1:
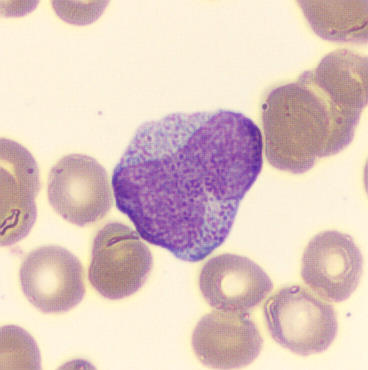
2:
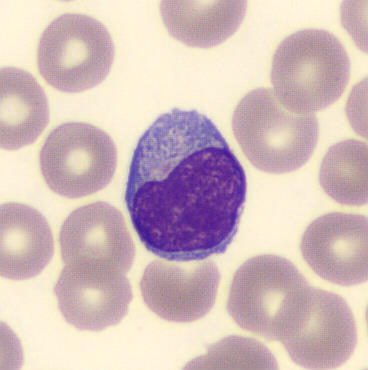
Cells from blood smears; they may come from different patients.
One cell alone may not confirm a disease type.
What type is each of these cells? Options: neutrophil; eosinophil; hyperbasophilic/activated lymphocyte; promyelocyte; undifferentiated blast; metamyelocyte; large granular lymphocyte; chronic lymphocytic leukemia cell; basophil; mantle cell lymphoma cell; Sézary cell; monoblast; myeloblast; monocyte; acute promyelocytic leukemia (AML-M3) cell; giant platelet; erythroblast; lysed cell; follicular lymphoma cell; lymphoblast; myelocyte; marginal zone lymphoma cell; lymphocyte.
1: acute promyelocytic leukemia (AML-M3) cell
2: hyperbasophilic/activated lymphocyte